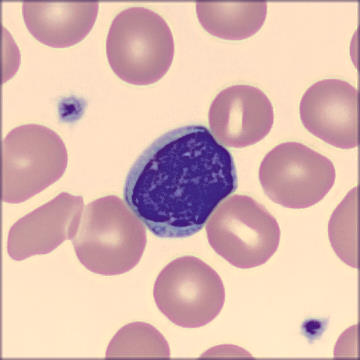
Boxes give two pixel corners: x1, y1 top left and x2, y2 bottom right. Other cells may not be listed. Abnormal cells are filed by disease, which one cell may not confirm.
Peripheral blood smear.
Chronic lymphocytic leukemia cell: x1=124 y1=122 x2=237 y2=239